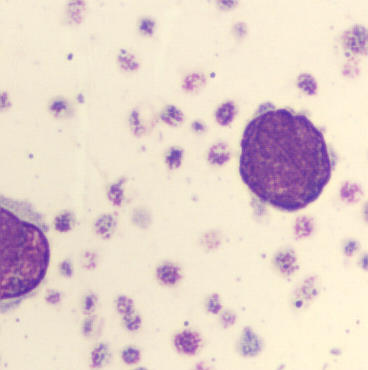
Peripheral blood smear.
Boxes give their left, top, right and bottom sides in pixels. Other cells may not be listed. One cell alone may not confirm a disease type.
Sézary cell: left=237, top=101, right=335, bottom=213